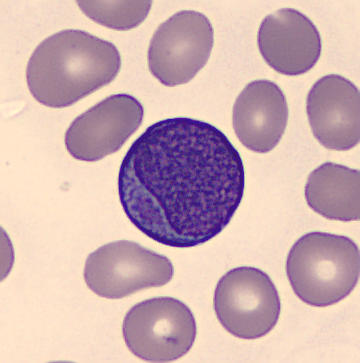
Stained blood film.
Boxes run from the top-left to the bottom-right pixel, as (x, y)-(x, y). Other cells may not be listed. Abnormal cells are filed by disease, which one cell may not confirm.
Myeloblast: (116, 115)-(248, 249)